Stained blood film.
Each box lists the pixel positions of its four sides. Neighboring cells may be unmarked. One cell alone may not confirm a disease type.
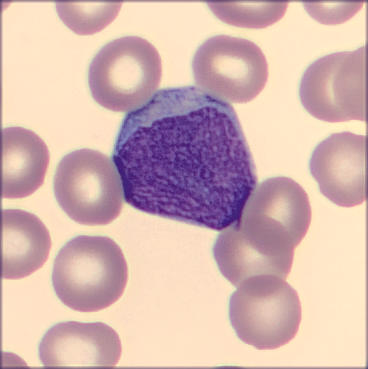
Undifferentiated blast: left=107, top=84, right=256, bottom=231